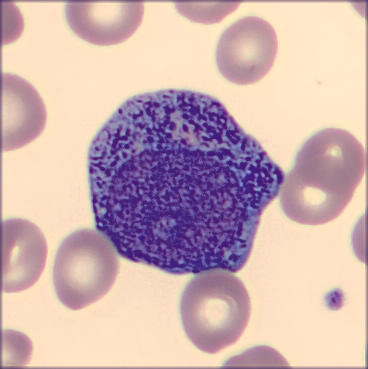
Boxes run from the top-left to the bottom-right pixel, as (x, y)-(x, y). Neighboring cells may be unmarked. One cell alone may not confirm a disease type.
Peripheral blood smear.
Promyelocyte: (84, 84)-(282, 278)